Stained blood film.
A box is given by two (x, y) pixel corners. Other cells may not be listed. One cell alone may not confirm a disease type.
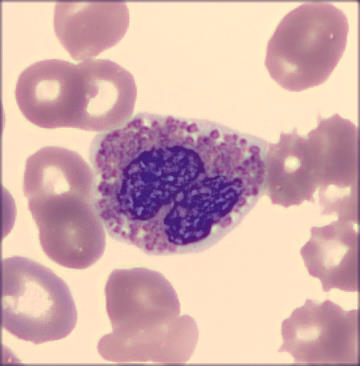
Eosinophil: (91, 107)-(264, 257)